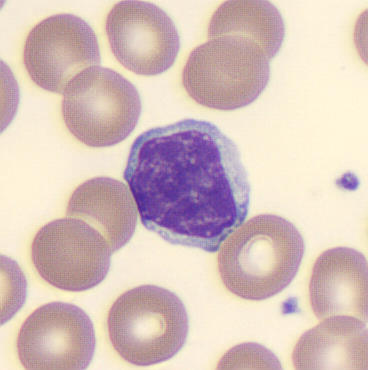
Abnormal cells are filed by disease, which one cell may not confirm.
Microscope photo of a blood film.
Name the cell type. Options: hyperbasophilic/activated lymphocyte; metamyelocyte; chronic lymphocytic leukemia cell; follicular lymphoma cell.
This is a chronic lymphocytic leukemia cell.